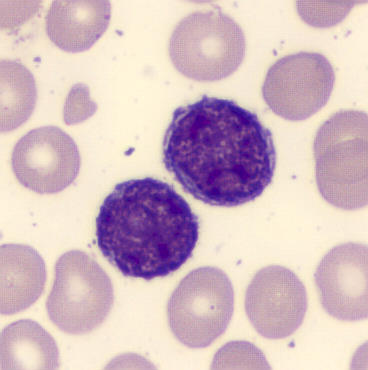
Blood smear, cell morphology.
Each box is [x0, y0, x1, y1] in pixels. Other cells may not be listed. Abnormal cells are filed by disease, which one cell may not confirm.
Lymphoblast: [92, 174, 201, 281]
Lymphoblast: [160, 93, 278, 209]